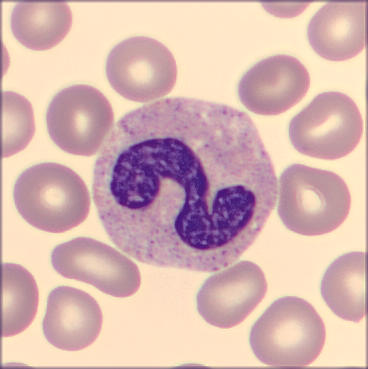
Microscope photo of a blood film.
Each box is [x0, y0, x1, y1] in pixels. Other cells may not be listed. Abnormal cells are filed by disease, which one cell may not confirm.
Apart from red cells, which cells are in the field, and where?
Neutrophil: [89, 95, 278, 275]